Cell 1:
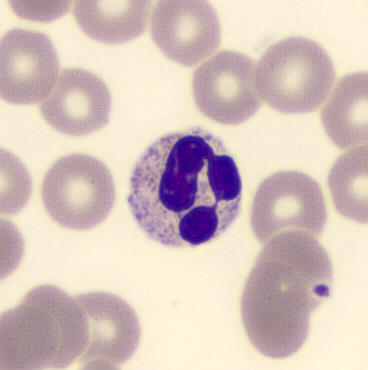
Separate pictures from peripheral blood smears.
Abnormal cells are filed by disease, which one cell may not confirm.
Neutrophil.
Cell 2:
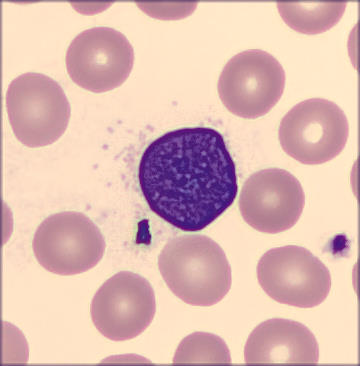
Lysed cell.
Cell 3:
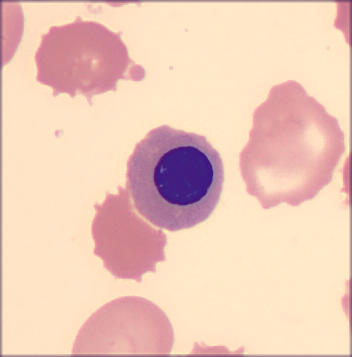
Erythroblast.
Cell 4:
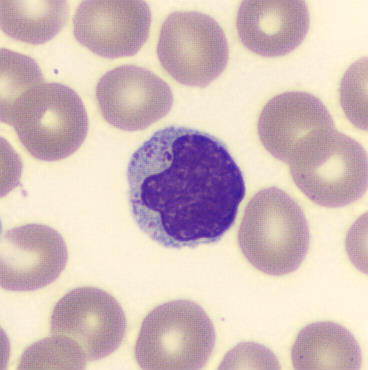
Large granular lymphocyte.